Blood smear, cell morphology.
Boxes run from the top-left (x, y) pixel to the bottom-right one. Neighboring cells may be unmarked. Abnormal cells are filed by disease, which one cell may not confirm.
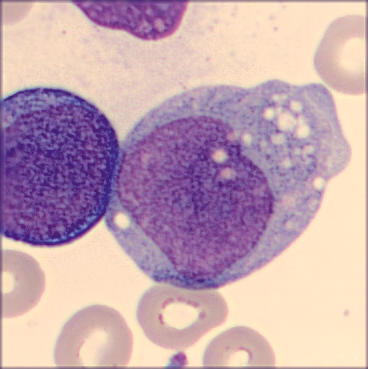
Monoblast: (0, 85) to (123, 242)
Monoblast: (112, 78) to (345, 294)